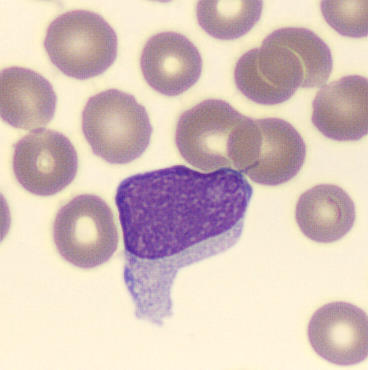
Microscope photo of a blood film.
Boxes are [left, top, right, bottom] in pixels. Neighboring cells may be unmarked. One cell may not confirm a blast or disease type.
Undifferentiated blast: [111, 159, 256, 327]